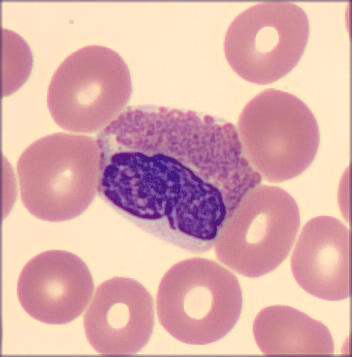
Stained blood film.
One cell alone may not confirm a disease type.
Cell type: eosinophil.